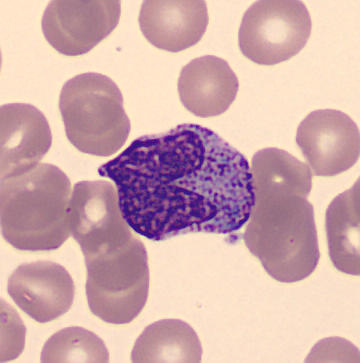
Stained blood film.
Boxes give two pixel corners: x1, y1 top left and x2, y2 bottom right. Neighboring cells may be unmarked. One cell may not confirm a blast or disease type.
x1=99 y1=120 x2=256 y2=243: metamyelocyte